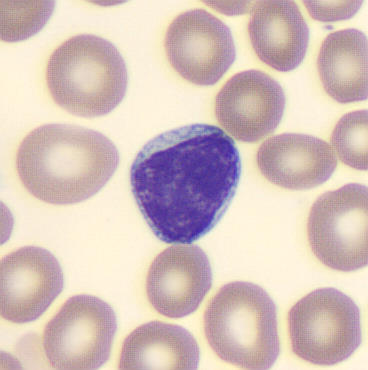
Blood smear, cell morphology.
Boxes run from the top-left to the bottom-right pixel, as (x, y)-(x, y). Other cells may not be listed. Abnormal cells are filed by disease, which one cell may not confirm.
Chronic lymphocytic leukemia cell: (128, 118)-(244, 244)